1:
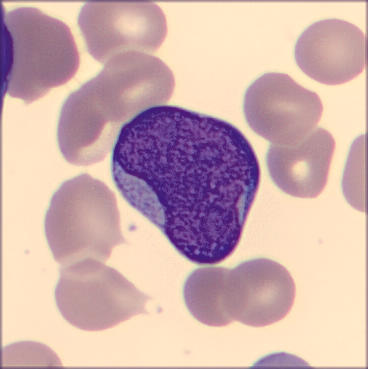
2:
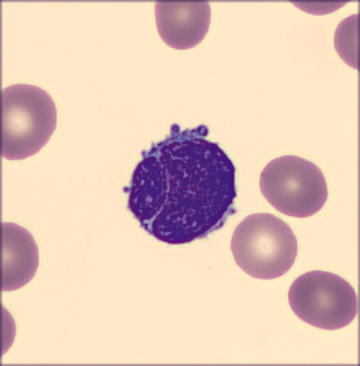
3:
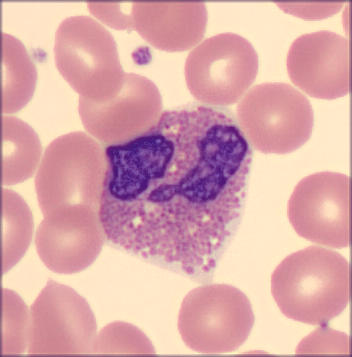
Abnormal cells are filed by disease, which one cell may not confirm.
Separate pictures from peripheral blood smears.
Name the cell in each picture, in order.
1: myeloblast
2: follicular lymphoma cell
3: eosinophil